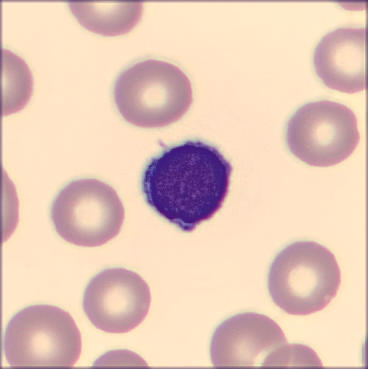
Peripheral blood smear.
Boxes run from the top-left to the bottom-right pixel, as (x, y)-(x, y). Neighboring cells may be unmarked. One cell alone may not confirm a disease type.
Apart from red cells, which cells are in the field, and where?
Chronic lymphocytic leukemia cell: (139, 138)-(232, 231)